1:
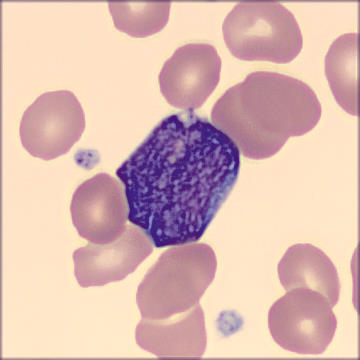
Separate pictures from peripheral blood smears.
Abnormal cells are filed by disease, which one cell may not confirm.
Lymphoblast.
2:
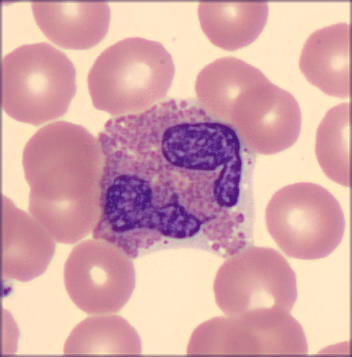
Eosinophil.
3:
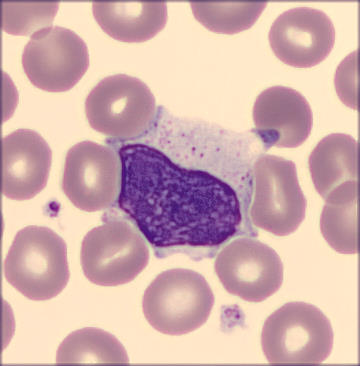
Large granular lymphocyte.
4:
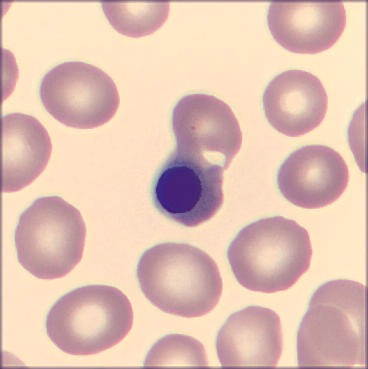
Erythroblast.